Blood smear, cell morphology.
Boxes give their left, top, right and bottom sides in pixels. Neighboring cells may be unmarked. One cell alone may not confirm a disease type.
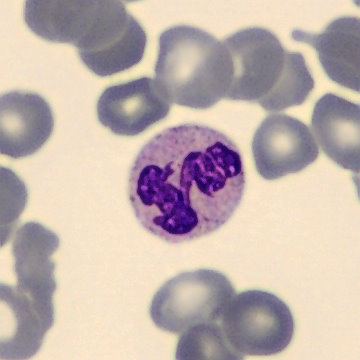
Neutrophil: left=126, top=119, right=249, bottom=247